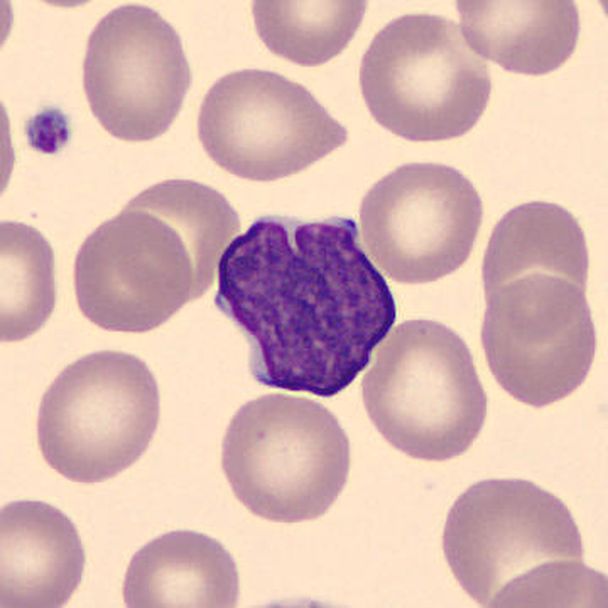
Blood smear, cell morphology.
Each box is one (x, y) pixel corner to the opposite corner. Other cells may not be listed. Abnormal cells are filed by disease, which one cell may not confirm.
(216, 210) to (397, 395): follicular lymphoma cell